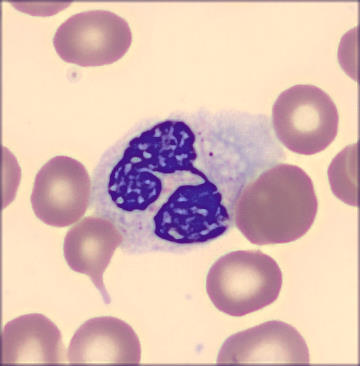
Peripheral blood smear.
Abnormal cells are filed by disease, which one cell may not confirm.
Cell type: neutrophil.